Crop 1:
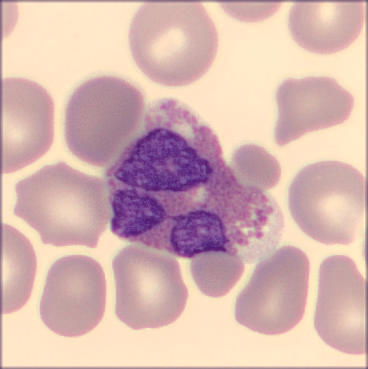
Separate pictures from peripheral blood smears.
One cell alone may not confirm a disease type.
Eosinophil.
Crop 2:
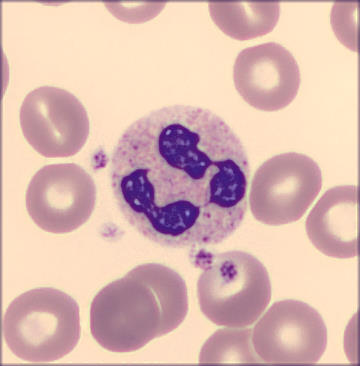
Neutrophil.
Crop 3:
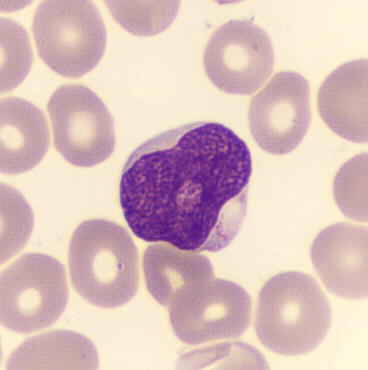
Myeloblast.
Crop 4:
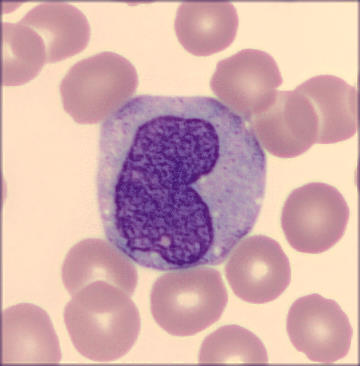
Monocyte.
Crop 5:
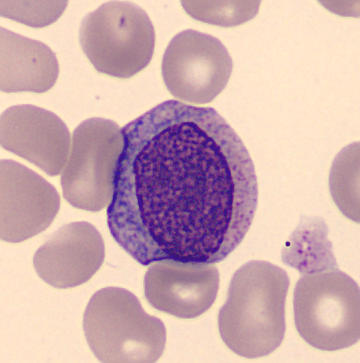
Myelocyte.
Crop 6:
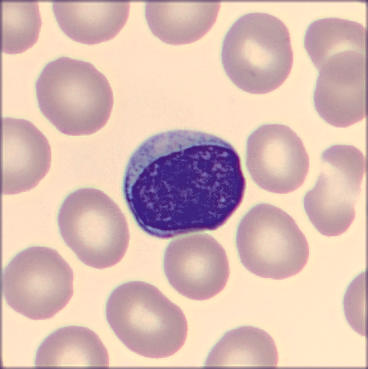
Chronic lymphocytic leukemia cell.